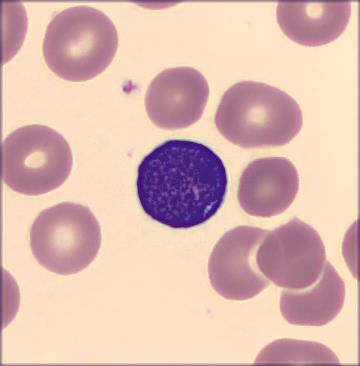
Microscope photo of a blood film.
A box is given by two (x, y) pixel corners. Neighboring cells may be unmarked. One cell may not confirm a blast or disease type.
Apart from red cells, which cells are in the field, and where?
Lymphoblast: (134, 136)-(227, 228)